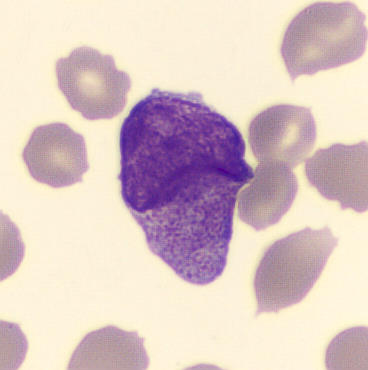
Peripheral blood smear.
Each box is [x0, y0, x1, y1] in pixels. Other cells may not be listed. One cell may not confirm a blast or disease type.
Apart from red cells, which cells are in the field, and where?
Acute promyelocytic leukemia (AML-M3) cell: [115, 85, 248, 290]